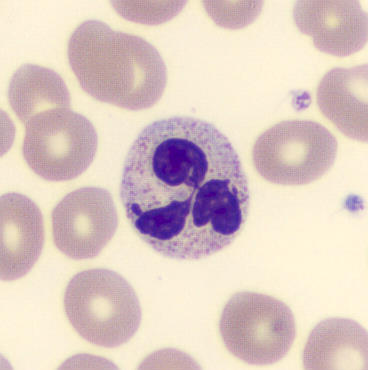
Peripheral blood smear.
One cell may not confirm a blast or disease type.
Neutrophil.